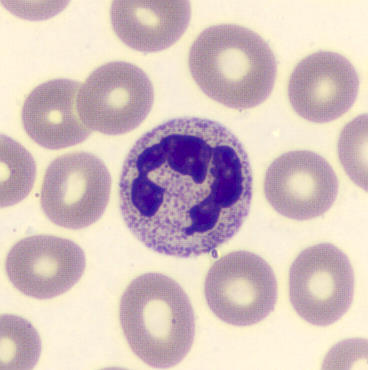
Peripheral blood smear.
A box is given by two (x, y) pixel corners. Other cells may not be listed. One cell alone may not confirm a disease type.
Neutrophil: (115, 114)-(257, 261)